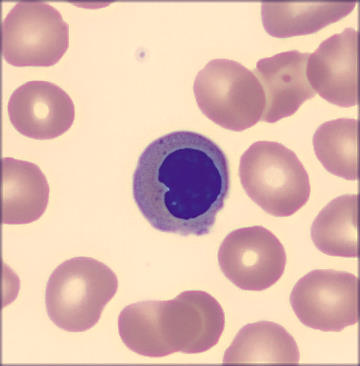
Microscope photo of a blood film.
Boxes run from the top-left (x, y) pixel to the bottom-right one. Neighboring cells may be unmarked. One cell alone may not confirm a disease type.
Erythroblast: (131, 128) to (230, 237)